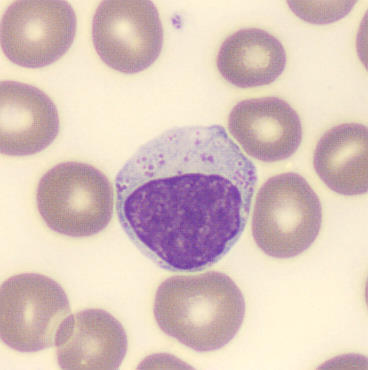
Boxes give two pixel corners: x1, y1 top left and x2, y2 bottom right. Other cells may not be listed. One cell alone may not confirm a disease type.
Peripheral blood smear.
Large granular lymphocyte: x1=113 y1=121 x2=258 y2=274